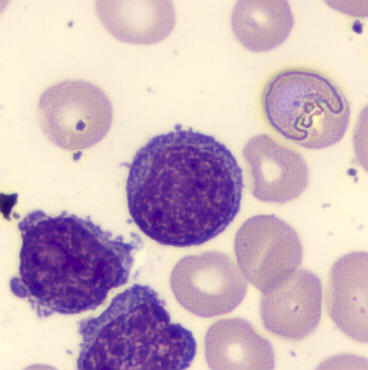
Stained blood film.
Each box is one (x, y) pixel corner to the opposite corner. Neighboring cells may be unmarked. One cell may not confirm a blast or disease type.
Lymphoblast: (6, 207) to (137, 318)
Lymphoblast: (124, 124) to (245, 251)